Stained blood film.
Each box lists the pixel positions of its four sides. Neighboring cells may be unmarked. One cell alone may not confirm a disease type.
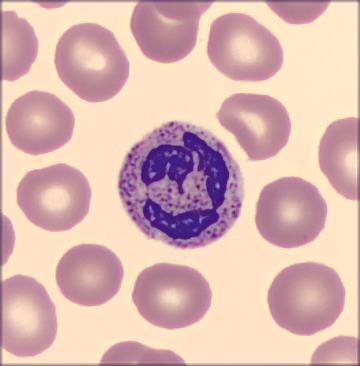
Neutrophil: left=115, top=119, right=245, bottom=250